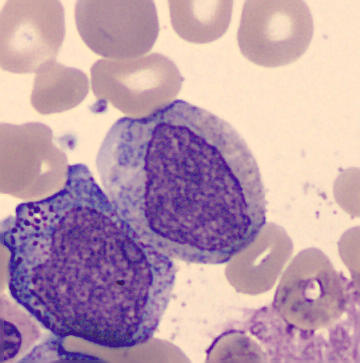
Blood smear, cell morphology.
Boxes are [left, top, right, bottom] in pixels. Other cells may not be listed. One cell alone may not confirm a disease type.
[97, 99, 269, 266]: myelocyte